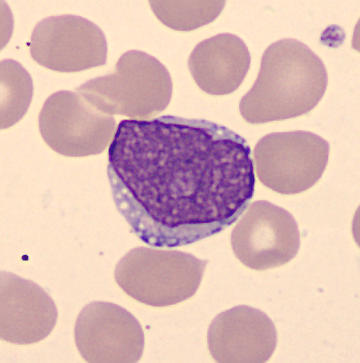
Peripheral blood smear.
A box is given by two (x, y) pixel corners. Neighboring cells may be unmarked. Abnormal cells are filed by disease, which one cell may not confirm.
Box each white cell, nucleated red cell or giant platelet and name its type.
Mantle cell lymphoma cell: (106, 110)-(253, 250)